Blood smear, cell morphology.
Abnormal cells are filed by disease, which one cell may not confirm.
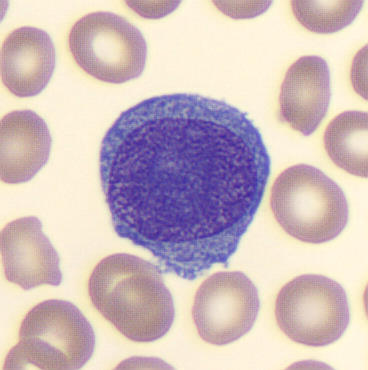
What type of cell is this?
The cell is a monoblast.